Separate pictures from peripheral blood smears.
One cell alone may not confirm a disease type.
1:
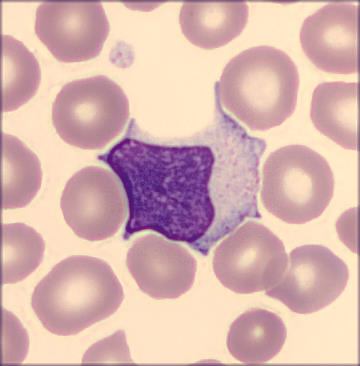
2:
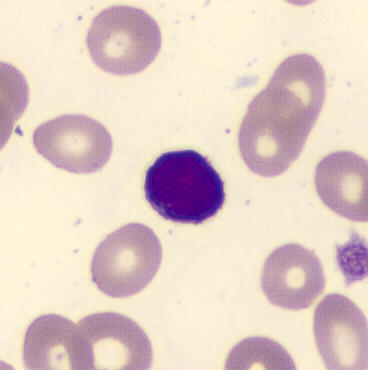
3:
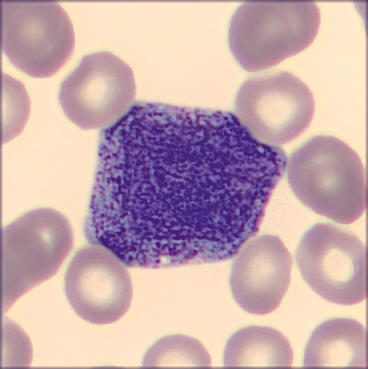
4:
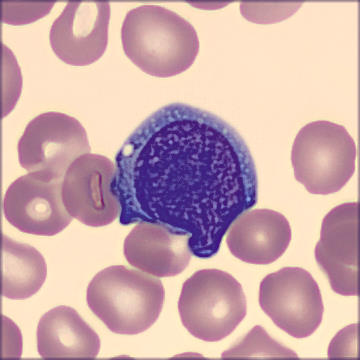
1: large granular lymphocyte
2: lymphocyte
3: myeloblast
4: lymphoblast